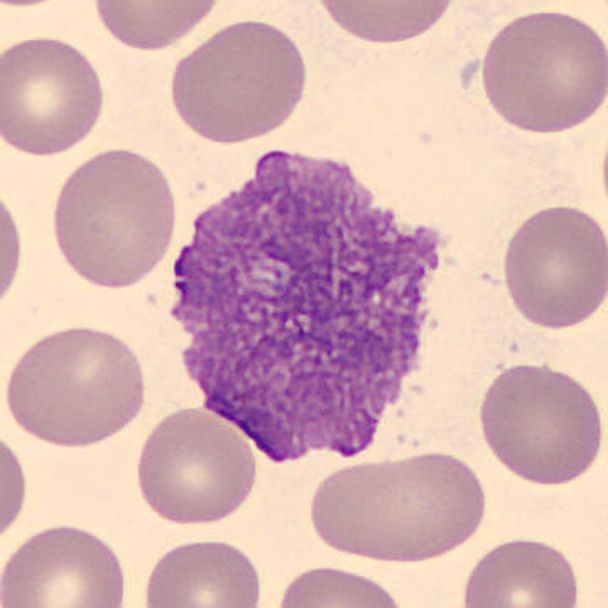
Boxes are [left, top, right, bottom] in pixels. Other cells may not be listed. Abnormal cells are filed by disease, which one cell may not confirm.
Stained blood film.
Lysed cell: [168, 148, 441, 463]